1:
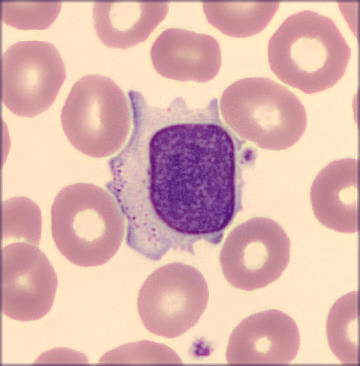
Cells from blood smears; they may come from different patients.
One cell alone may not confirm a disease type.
Large granular lymphocyte.
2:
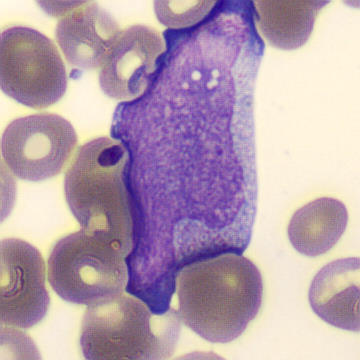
Acute promyelocytic leukemia (AML-M3) cell.
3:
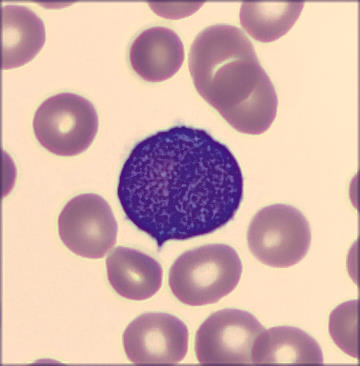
Undifferentiated blast.
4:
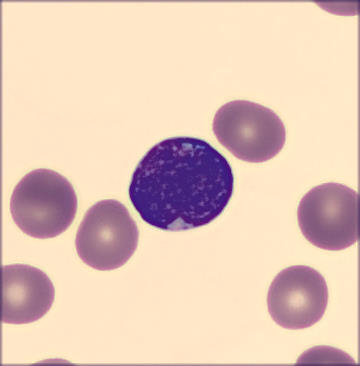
Follicular lymphoma cell.